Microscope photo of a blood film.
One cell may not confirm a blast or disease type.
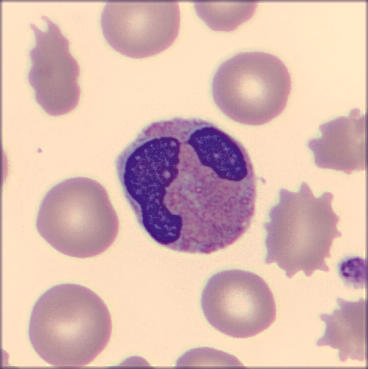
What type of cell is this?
Eosinophil.